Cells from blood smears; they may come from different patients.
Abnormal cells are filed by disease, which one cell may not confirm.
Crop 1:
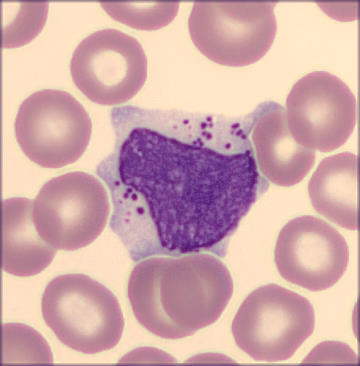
Large granular lymphocyte.
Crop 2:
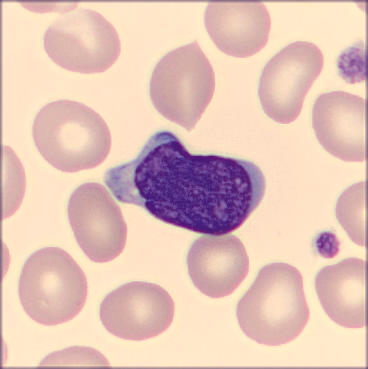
Sézary cell.